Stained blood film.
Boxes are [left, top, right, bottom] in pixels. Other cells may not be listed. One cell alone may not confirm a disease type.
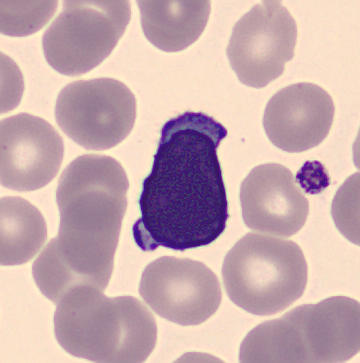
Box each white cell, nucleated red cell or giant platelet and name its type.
Sézary cell: [136, 108, 228, 253]